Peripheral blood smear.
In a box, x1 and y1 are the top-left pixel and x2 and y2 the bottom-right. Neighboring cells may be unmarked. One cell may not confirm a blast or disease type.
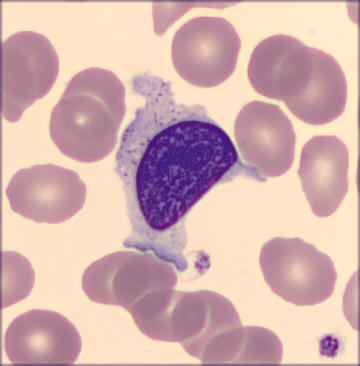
Large granular lymphocyte: x1=115 y1=97 x2=236 y2=262